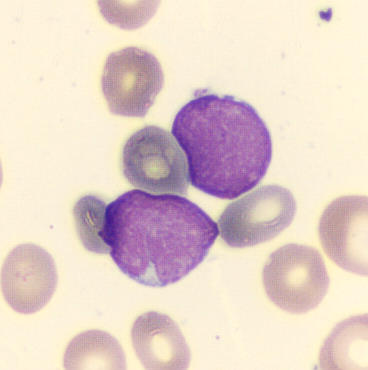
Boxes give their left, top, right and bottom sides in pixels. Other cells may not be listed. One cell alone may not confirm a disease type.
Stained blood film.
left=82, top=188, right=220, bottom=289: lymphoblast
left=171, top=88, right=274, bottom=198: lymphoblast